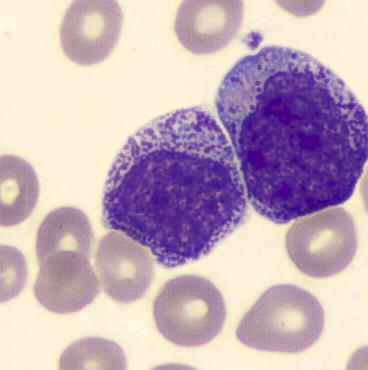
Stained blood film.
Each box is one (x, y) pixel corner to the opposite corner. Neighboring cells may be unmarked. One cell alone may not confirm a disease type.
Myelocyte: (98, 104) to (251, 269)
Promyelocyte: (209, 17) to (354, 223)